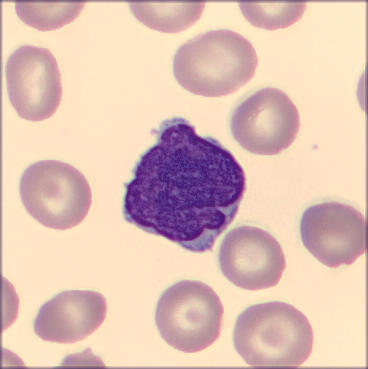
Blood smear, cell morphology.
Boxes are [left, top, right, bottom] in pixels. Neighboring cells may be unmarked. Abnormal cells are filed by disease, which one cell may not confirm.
[120, 118, 247, 253]: lymphoblast